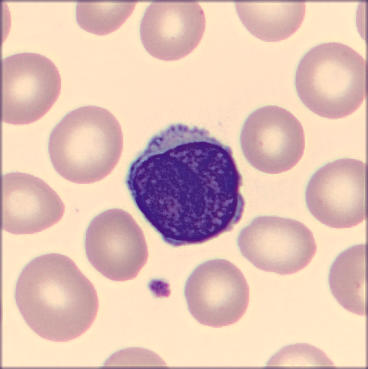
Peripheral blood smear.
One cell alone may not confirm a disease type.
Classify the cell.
Sézary cell.